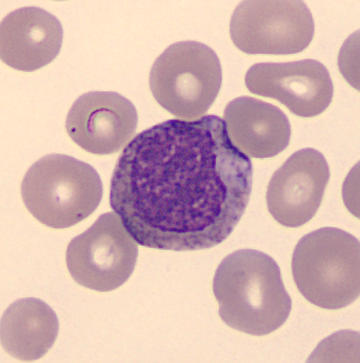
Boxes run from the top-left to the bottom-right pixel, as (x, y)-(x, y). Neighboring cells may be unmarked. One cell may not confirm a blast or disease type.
Peripheral blood smear.
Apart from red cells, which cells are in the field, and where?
Myelocyte: (107, 113)-(254, 253)